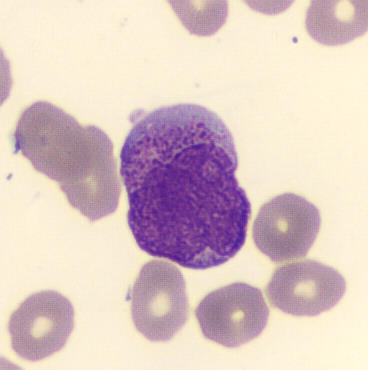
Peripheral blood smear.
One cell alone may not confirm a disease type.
Classified as an acute promyelocytic leukemia (AML-M3) cell.